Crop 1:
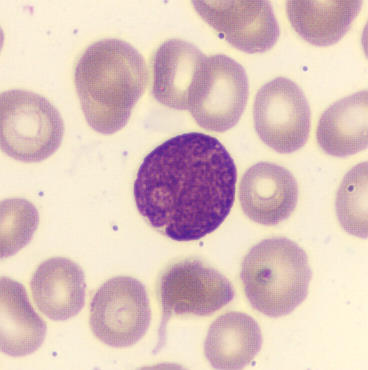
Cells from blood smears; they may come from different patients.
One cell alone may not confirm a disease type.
Lymphoblast.
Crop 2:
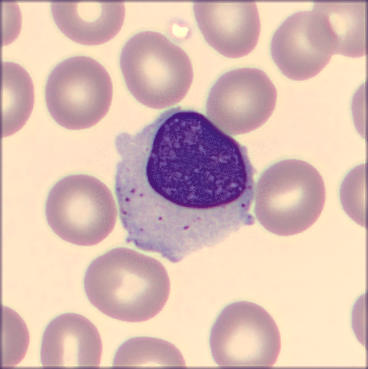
Large granular lymphocyte.
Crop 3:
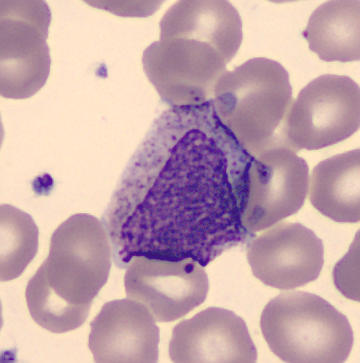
Myelocyte.
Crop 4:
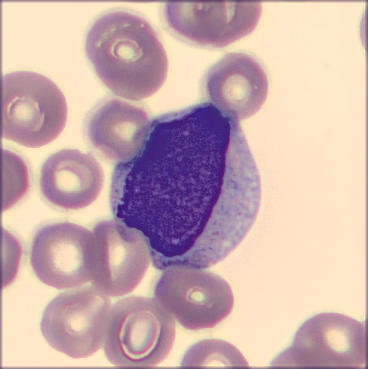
Myeloblast.